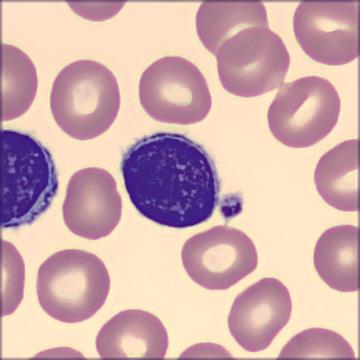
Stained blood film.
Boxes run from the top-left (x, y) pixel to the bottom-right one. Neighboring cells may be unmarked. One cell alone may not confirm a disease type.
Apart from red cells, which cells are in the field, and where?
Chronic lymphocytic leukemia cell: (0, 128) to (60, 228)
Chronic lymphocytic leukemia cell: (121, 130) to (220, 229)